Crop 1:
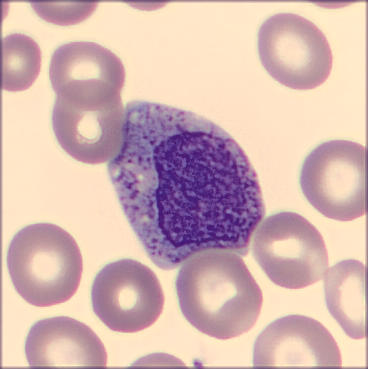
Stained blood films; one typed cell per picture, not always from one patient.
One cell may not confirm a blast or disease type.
Myelocyte.
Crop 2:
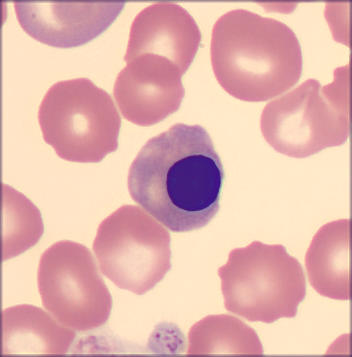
Erythroblast.
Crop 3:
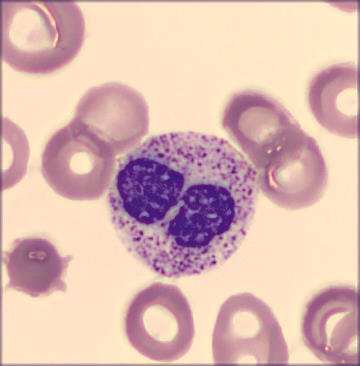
Neutrophil.